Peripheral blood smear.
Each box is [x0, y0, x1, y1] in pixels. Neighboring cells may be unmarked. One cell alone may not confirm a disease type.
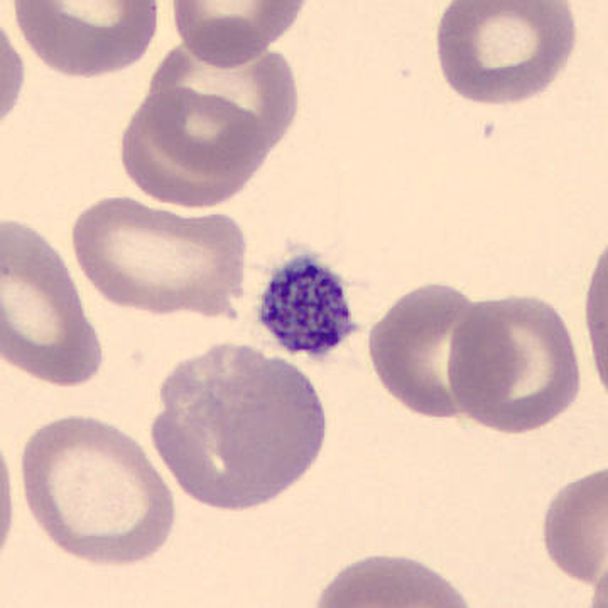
Giant platelet: [246, 228, 354, 368]